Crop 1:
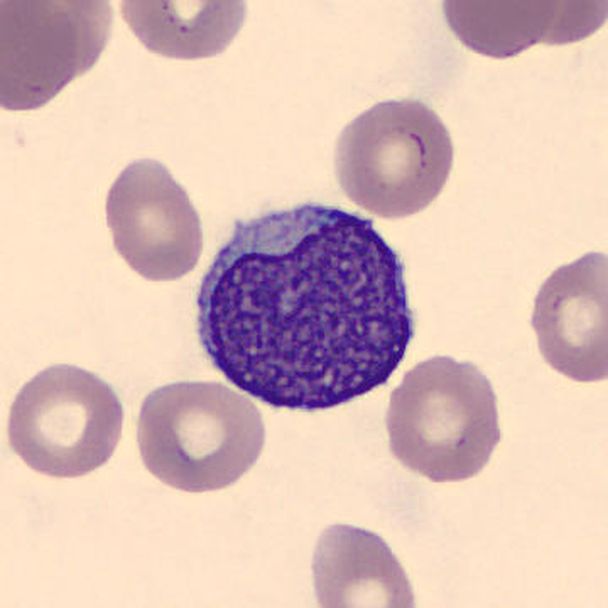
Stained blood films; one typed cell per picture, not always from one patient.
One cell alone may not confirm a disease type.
Myeloblast.
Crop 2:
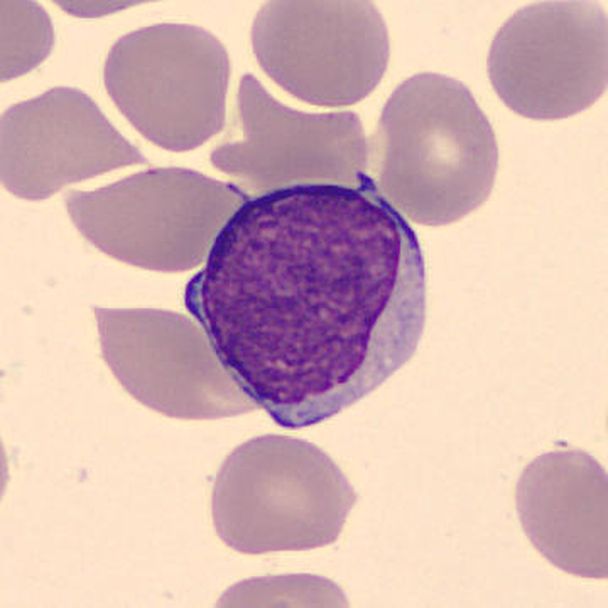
Marginal zone lymphoma cell.